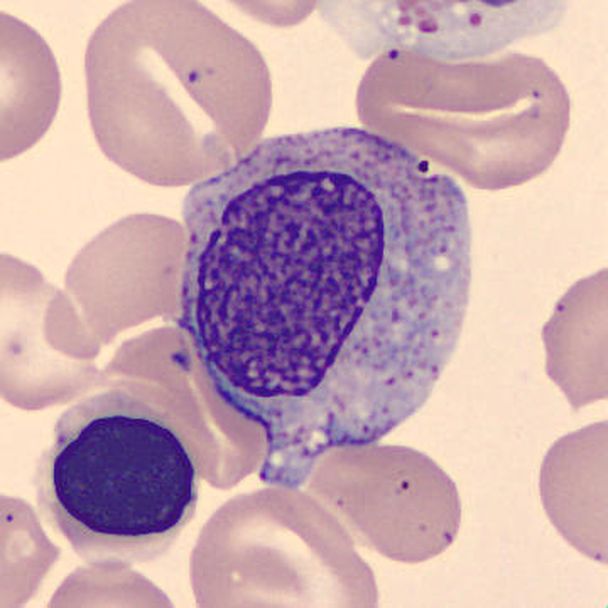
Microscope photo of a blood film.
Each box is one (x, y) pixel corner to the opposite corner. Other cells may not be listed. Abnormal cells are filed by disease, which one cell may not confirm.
Erythroblast: (14, 396) to (218, 532)
Myelocyte: (180, 123) to (473, 472)